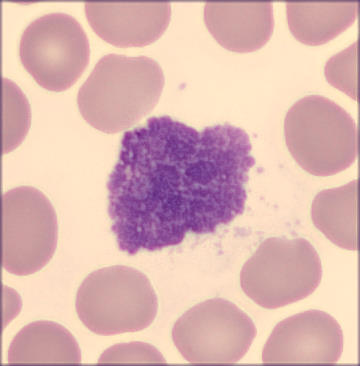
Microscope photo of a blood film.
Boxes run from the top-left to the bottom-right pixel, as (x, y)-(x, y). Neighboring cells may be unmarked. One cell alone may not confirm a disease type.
(102, 114)-(251, 256): lysed cell